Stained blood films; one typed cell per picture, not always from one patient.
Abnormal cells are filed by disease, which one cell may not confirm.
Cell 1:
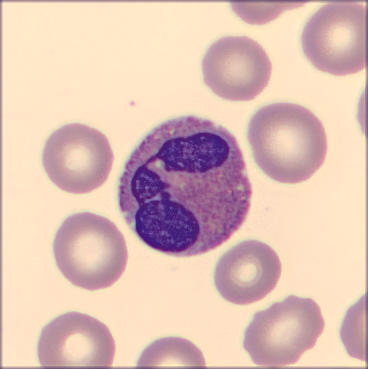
Eosinophil.
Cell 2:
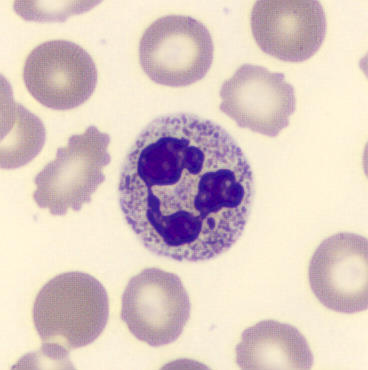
Neutrophil.
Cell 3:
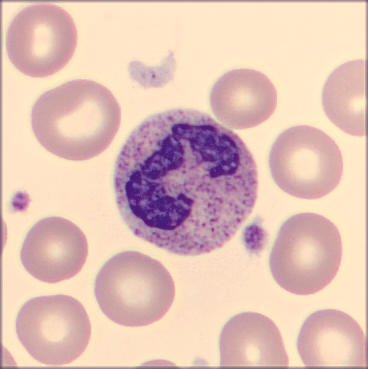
Neutrophil.